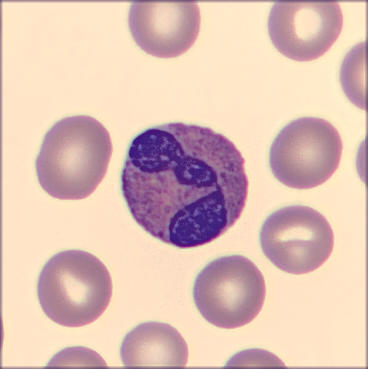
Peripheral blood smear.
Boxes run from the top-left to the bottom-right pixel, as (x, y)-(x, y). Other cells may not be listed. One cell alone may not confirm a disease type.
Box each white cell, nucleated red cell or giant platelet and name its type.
Eosinophil: (119, 117)-(248, 251)